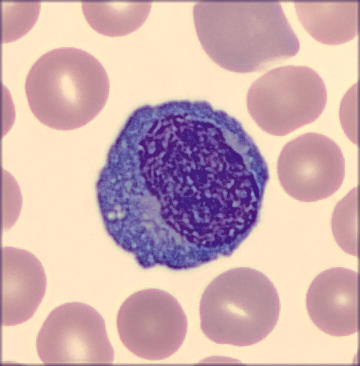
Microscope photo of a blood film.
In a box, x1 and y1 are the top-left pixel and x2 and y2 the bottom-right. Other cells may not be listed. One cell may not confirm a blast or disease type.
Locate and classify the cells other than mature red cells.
Hyperbasophilic/activated lymphocyte: x1=91 y1=97 x2=269 y2=273